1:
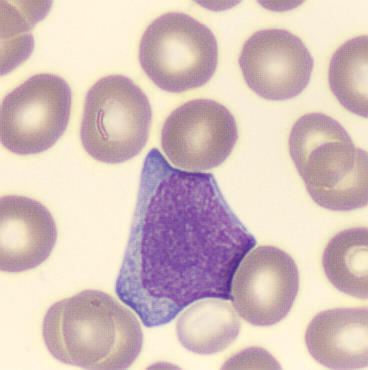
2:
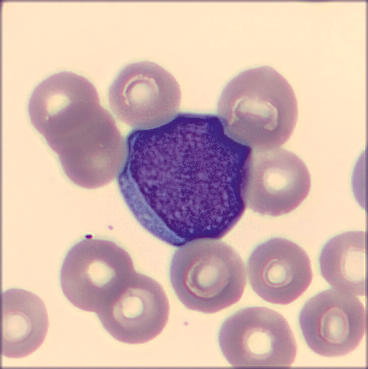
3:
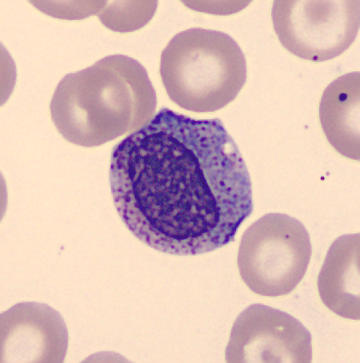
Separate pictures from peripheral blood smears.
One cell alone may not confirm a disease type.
1: undifferentiated blast
2: undifferentiated blast
3: myelocyte